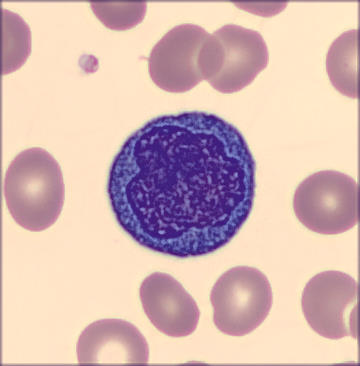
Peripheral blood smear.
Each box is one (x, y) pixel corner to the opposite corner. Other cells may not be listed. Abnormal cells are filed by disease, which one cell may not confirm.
Hyperbasophilic/activated lymphocyte: (104, 109) to (258, 260)